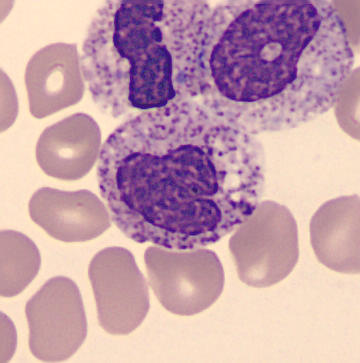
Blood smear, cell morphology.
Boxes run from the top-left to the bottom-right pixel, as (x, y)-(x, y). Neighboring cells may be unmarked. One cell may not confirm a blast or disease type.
(95, 101)-(265, 253): metamyelocyte